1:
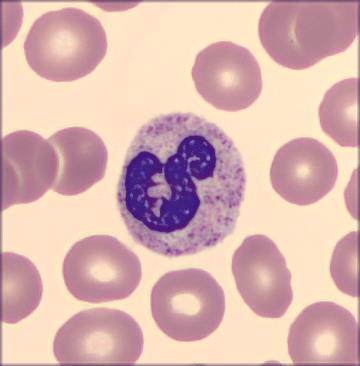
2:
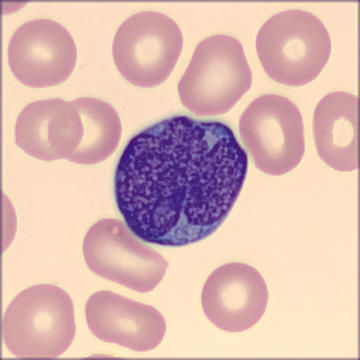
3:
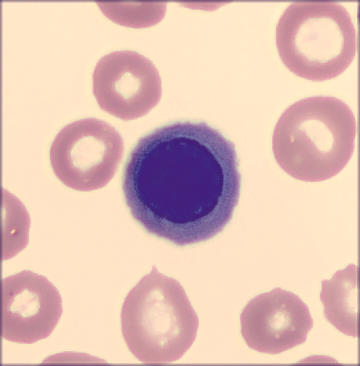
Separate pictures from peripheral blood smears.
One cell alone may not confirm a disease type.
1: neutrophil
2: undifferentiated blast
3: erythroblast